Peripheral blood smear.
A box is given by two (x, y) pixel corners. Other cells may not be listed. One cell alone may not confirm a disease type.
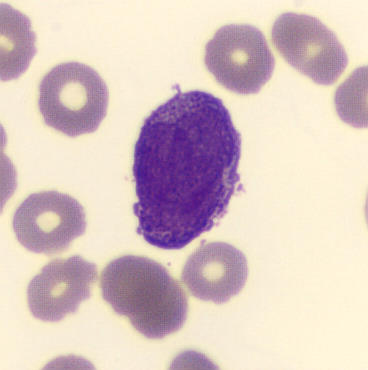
Acute promyelocytic leukemia (AML-M3) cell: (129, 89)-(244, 249)